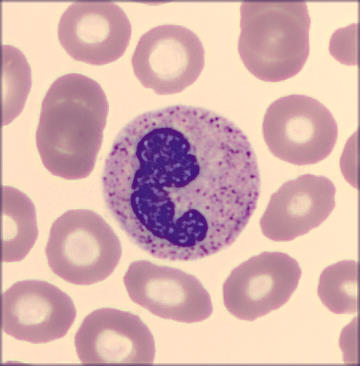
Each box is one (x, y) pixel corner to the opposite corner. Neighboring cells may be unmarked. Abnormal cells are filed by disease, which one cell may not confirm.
Stained blood film.
Neutrophil: (101, 102) to (261, 261)